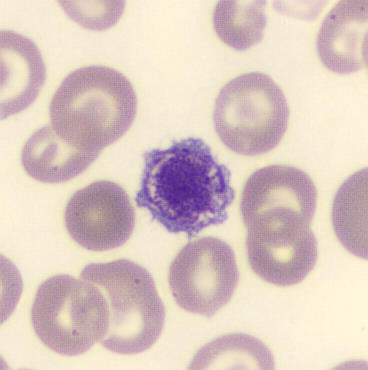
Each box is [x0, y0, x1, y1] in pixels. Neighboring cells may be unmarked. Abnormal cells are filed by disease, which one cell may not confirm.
Stained blood film.
Giant platelet: [135, 134, 235, 238]